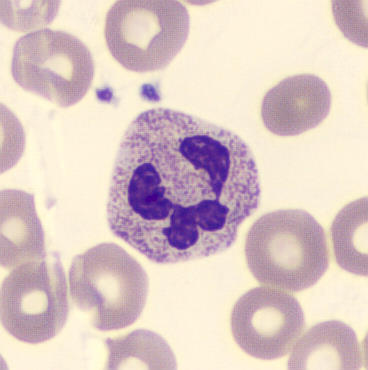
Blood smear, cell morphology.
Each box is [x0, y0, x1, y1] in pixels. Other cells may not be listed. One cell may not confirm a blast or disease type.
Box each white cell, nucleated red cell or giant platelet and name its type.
Neutrophil: [104, 107, 261, 266]